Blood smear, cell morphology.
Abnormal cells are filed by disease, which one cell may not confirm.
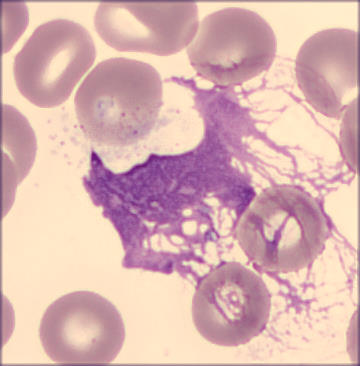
Cell type: lysed cell.